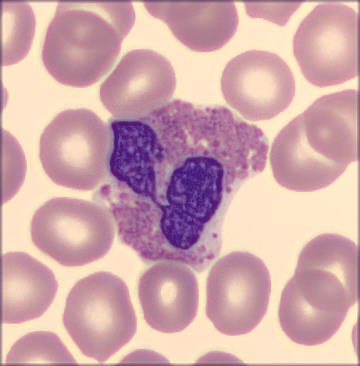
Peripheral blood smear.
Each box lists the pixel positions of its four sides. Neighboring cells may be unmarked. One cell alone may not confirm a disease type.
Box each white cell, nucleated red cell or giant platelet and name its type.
Eosinophil: left=102, top=98, right=264, bottom=271